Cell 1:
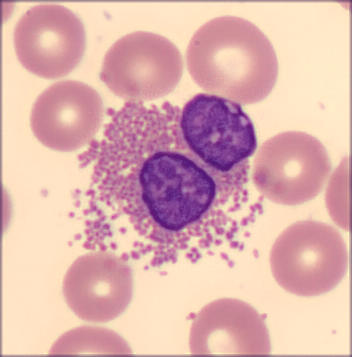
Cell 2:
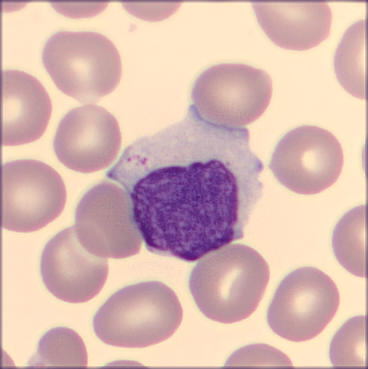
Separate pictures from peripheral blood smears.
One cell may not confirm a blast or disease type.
Cell 1: eosinophil
Cell 2: large granular lymphocyte